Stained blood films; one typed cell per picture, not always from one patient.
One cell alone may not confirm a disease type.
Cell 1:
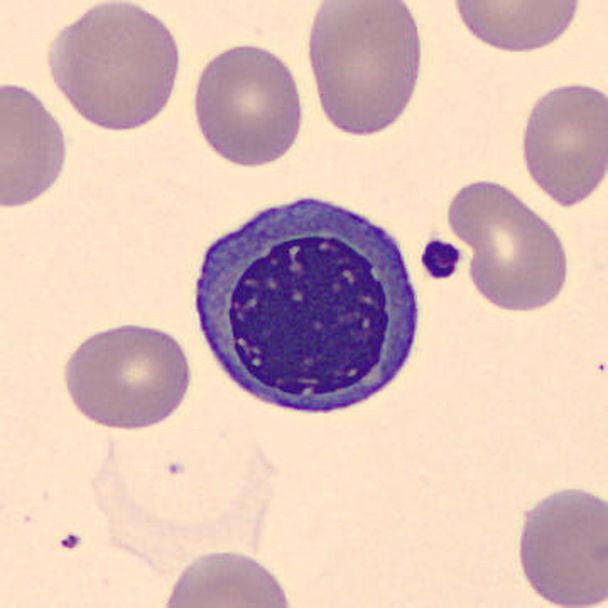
Erythroblast.
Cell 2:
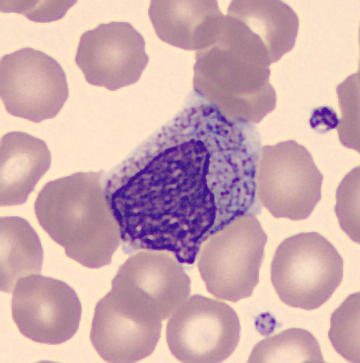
Myelocyte.
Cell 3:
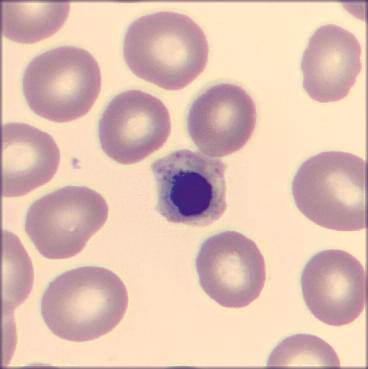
Erythroblast.
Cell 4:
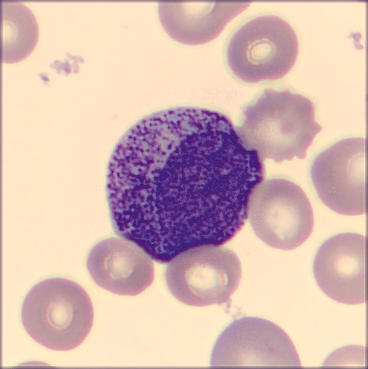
Myelocyte.